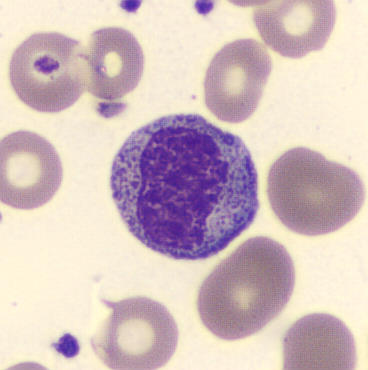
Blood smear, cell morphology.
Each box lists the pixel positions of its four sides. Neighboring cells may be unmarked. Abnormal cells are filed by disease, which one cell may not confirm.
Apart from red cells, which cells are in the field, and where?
Myelocyte: left=107, top=111, right=261, bottom=262